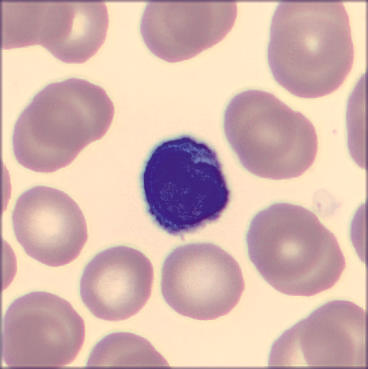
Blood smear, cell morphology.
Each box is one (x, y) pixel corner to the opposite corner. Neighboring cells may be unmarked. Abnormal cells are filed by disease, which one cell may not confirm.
Lymphocyte: (137, 132) to (229, 236)